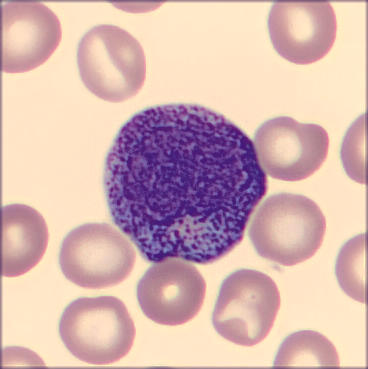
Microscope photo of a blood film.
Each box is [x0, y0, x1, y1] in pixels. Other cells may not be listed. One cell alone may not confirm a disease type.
Promyelocyte: [100, 99, 266, 266]